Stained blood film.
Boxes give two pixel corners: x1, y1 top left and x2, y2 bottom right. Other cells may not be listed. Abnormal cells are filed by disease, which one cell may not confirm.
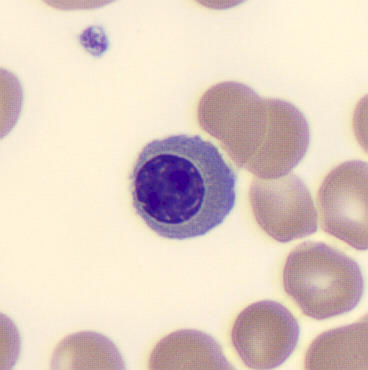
x1=128 y1=133 x2=238 y2=242: erythroblast